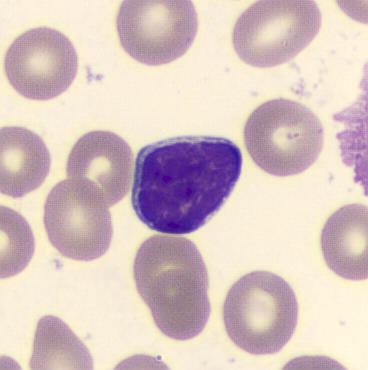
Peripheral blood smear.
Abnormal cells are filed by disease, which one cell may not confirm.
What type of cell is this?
Chronic lymphocytic leukemia cell.